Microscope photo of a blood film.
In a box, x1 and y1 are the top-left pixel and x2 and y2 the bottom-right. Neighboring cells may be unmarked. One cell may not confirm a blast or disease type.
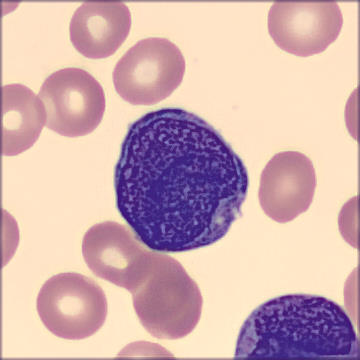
x1=112 y1=105 x2=249 y2=252: acute promyelocytic leukemia (AML-M3) cell
x1=215 y1=278 x2=355 y2=360: acute promyelocytic leukemia (AML-M3) cell